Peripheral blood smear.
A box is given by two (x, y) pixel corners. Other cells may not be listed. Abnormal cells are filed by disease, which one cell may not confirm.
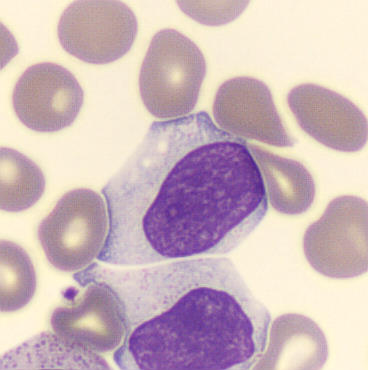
Hyperbasophilic/activated lymphocyte: (96, 107)-(269, 260)